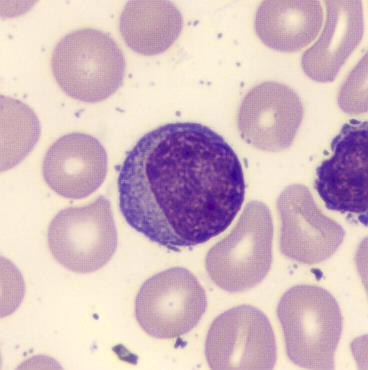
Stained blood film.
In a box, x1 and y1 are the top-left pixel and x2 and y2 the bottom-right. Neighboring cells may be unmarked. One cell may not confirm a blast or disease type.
Lymphoblast: x1=113 y1=119 x2=248 y2=252